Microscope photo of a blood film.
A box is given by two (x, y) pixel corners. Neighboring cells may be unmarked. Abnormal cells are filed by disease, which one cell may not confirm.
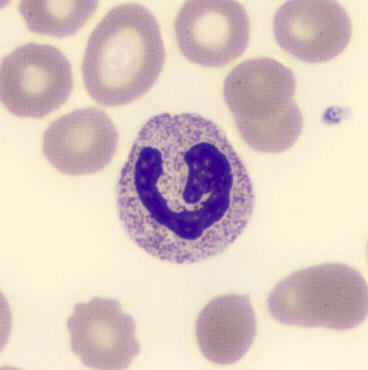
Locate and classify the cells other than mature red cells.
Neutrophil: (114, 109)-(256, 267)